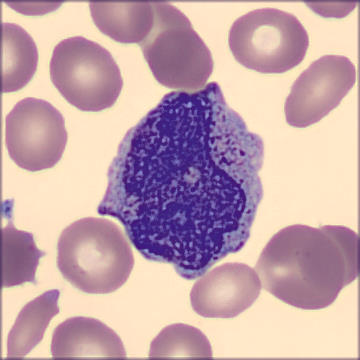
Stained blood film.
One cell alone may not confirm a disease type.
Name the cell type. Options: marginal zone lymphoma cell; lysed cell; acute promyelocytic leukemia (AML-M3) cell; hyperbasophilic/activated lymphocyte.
This is an acute promyelocytic leukemia (AML-M3) cell.